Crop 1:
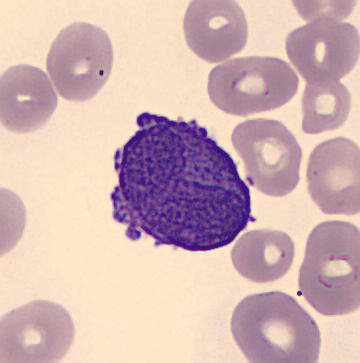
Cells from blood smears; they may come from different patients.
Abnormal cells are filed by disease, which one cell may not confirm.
Acute promyelocytic leukemia (AML-M3) cell.
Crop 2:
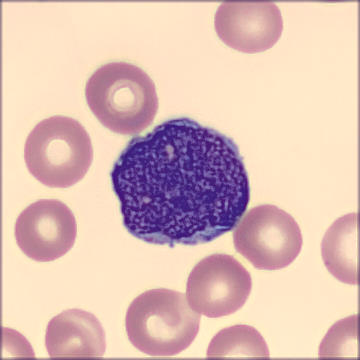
Acute promyelocytic leukemia (AML-M3) cell.